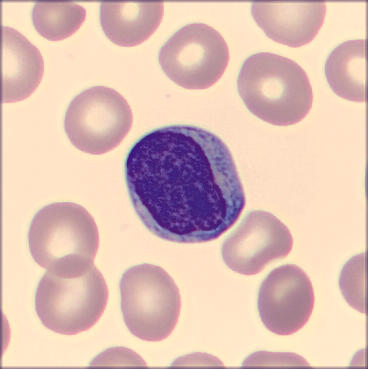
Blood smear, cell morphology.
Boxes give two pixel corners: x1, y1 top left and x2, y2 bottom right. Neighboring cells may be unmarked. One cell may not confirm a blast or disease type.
Chronic lymphocytic leukemia cell: x1=122 y1=122 x2=246 y2=245